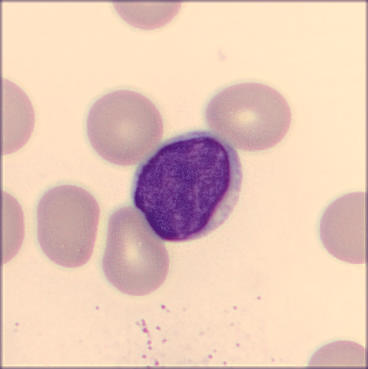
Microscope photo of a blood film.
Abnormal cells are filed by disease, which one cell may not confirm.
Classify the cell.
This is a chronic lymphocytic leukemia cell.